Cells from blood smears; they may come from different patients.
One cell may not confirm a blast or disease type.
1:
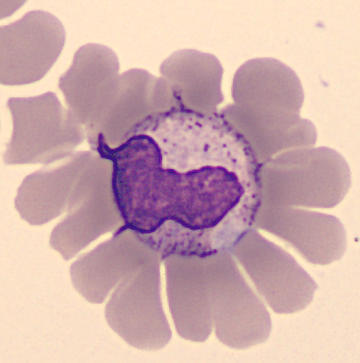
Metamyelocyte.
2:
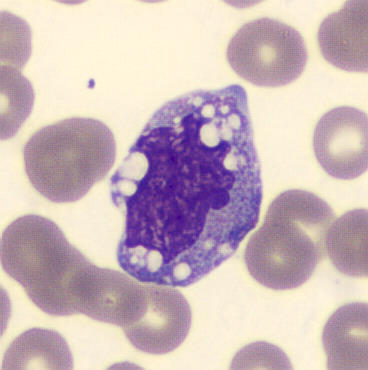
Monocyte.
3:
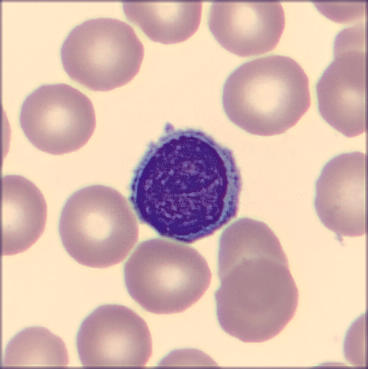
Lymphocyte.
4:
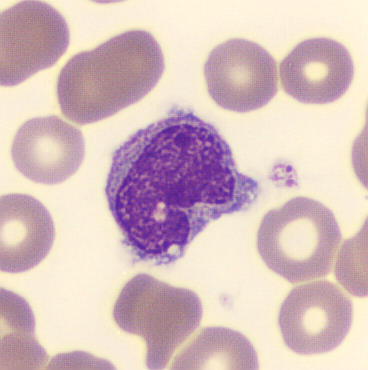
Monocyte.